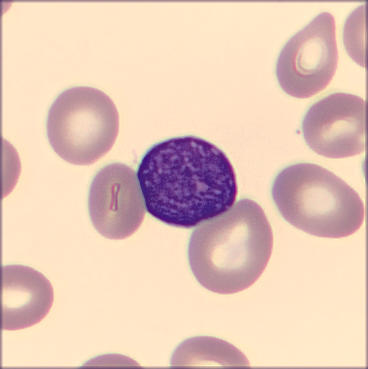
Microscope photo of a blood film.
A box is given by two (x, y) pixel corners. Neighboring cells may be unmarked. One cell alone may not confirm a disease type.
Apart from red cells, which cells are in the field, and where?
Lymphoblast: (135, 134)-(237, 229)